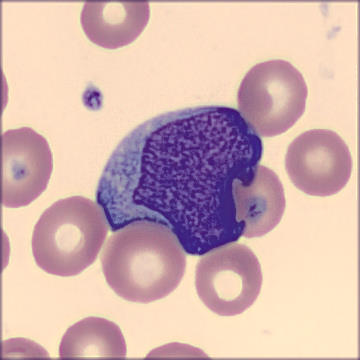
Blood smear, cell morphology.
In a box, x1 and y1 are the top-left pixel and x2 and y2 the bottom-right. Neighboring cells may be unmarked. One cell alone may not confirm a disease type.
Myeloblast: x1=97 y1=102 x2=268 y2=255